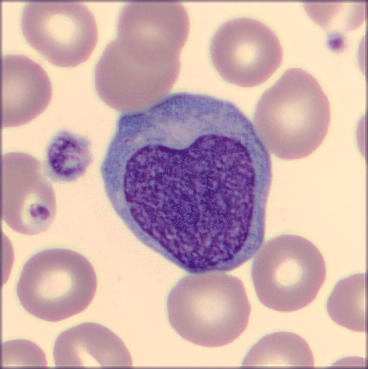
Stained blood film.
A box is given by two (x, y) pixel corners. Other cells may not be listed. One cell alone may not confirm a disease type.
(99, 90)-(274, 275): hyperbasophilic/activated lymphocyte